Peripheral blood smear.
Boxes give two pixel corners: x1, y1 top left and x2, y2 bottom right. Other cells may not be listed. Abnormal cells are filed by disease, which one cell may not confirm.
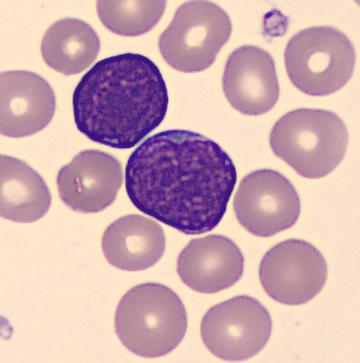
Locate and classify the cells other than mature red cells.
Lymphoblast: x1=70 y1=49 x2=169 y2=150
Lymphoblast: x1=124 y1=126 x2=237 y2=235